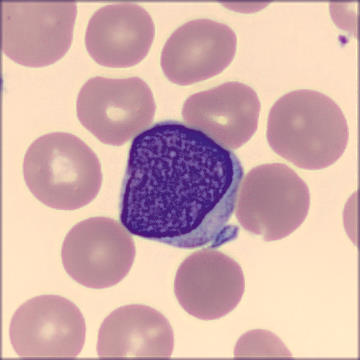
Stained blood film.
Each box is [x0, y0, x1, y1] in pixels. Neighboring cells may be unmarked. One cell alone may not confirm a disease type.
Undifferentiated blast: [118, 120, 242, 251]